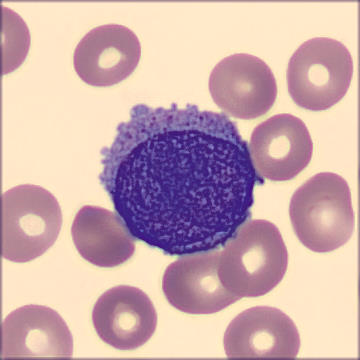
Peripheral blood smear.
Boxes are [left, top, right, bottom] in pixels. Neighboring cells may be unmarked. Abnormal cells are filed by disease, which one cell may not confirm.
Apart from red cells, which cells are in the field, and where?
Acute promyelocytic leukemia (AML-M3) cell: [99, 100, 258, 256]